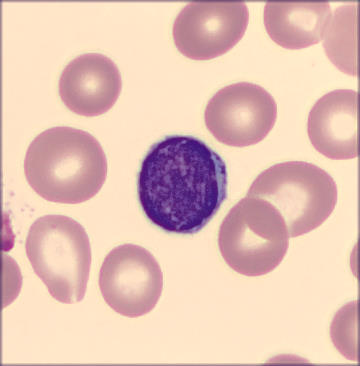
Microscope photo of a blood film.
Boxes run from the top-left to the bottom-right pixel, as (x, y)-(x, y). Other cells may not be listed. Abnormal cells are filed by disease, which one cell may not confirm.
Chronic lymphocytic leukemia cell: (134, 133)-(228, 236)